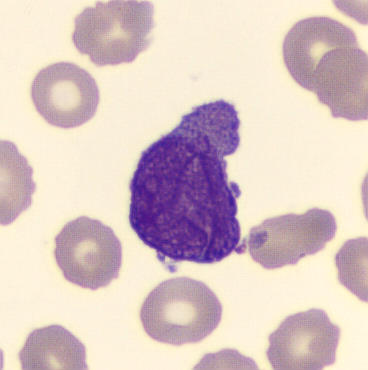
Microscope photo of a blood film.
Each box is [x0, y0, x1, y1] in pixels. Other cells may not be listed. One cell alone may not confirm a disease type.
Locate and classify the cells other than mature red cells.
Acute promyelocytic leukemia (AML-M3) cell: [126, 101, 245, 270]